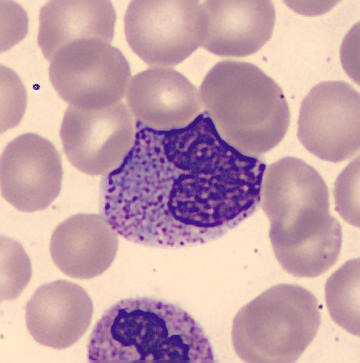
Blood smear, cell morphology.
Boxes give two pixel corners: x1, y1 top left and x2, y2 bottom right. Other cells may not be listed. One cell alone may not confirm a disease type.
Metamyelocyte: x1=99 y1=112 x2=266 y2=249